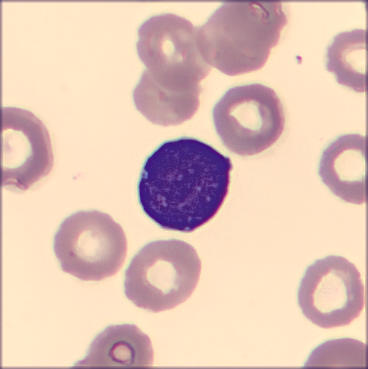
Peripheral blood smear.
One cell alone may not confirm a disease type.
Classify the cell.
This is a lymphoblast.